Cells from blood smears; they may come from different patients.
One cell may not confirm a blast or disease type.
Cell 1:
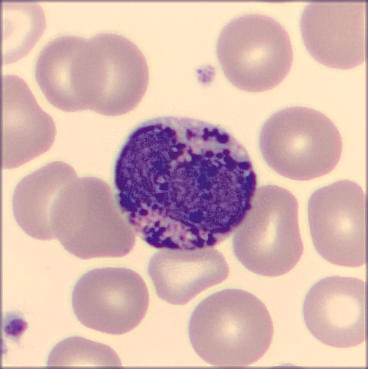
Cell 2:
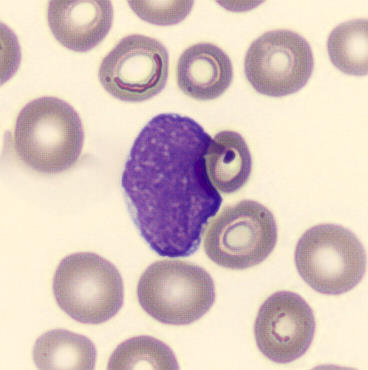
Cell 1: basophil
Cell 2: lymphoblast